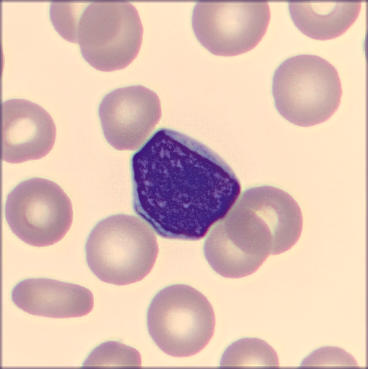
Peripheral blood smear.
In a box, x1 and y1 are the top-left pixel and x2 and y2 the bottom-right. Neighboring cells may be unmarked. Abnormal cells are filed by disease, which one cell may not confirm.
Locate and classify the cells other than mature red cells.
Chronic lymphocytic leukemia cell: x1=129 y1=125 x2=240 y2=240